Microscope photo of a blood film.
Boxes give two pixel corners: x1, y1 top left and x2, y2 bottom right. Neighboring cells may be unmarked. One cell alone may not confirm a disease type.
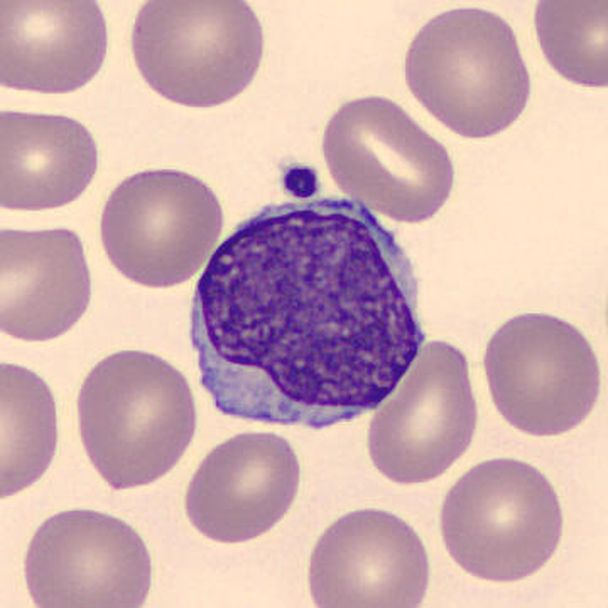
Marginal zone lymphoma cell: x1=188 y1=192 x2=427 y2=432